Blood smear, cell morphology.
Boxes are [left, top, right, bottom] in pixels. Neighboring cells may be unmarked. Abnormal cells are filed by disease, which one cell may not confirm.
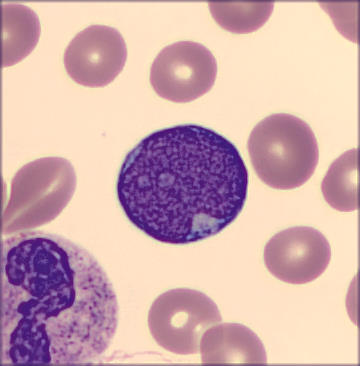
[114, 121, 250, 247]: lymphoblast